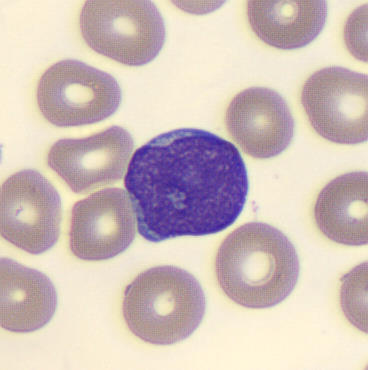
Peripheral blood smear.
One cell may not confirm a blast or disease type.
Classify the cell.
Undifferentiated blast.